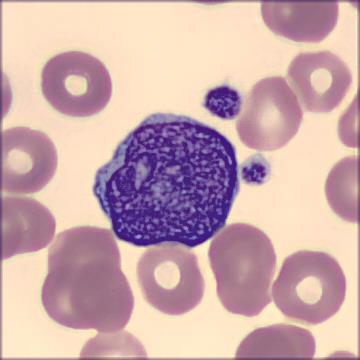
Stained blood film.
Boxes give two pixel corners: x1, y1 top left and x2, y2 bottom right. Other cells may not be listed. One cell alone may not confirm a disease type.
x1=92 y1=111 x2=241 y2=251: lymphoblast